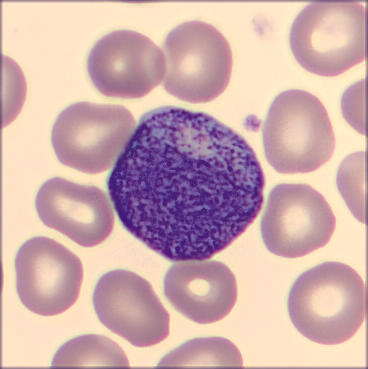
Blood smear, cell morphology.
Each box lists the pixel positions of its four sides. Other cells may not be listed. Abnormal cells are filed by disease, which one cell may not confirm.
left=105, top=105, right=266, bottom=261: myelocyte